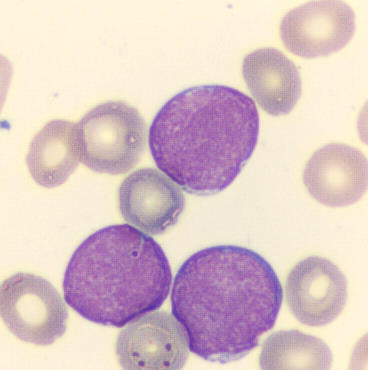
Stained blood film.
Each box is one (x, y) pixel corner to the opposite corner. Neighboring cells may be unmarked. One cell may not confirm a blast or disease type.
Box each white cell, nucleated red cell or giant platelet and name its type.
3 cells are marked: lymphoblast (3).
Lymphoblast: (59, 221) to (172, 327)
Lymphoblast: (148, 80) to (261, 198)
Lymphoblast: (170, 242) to (283, 363)